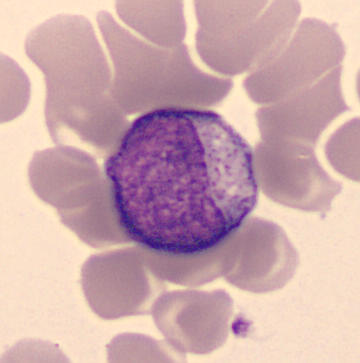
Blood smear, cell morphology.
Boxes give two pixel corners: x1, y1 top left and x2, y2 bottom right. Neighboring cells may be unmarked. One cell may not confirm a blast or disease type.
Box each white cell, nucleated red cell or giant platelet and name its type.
Myelocyte: x1=102 y1=104 x2=257 y2=284